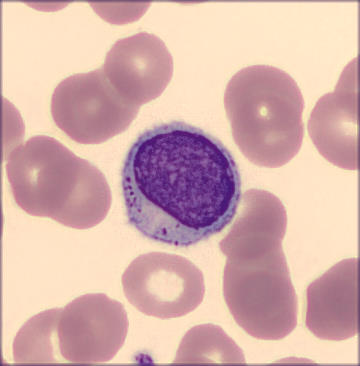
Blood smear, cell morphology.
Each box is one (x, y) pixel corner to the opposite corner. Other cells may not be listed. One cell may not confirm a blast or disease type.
(119, 121) to (242, 247): large granular lymphocyte